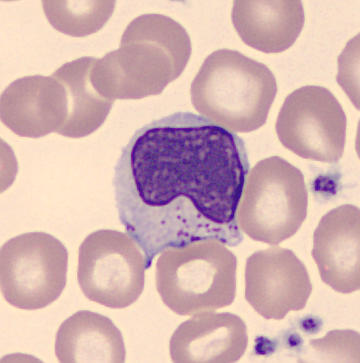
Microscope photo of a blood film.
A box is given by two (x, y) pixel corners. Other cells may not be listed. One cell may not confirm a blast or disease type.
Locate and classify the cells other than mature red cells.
Large granular lymphocyte: (110, 110)-(249, 260)